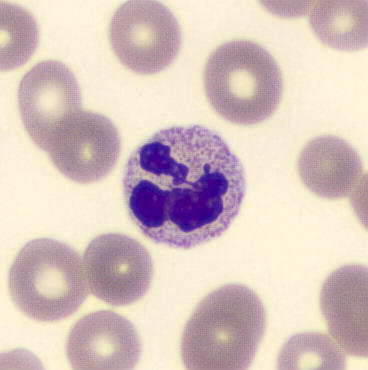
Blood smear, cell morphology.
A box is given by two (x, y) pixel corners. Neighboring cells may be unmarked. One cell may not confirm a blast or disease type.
Neutrophil: (121, 122)-(249, 250)